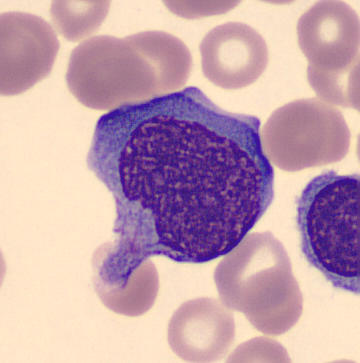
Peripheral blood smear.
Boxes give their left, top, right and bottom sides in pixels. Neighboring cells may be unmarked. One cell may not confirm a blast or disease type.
left=87, top=86, right=275, bottom=266: hyperbasophilic/activated lymphocyte